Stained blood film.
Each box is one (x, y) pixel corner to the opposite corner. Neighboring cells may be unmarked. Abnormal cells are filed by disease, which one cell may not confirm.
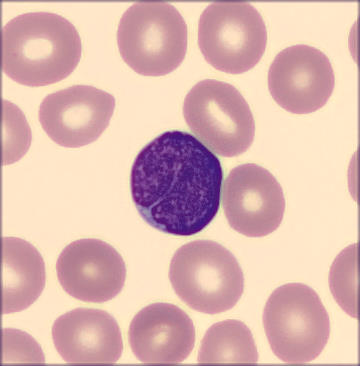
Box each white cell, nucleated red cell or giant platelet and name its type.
Follicular lymphoma cell: (127, 128) to (222, 238)